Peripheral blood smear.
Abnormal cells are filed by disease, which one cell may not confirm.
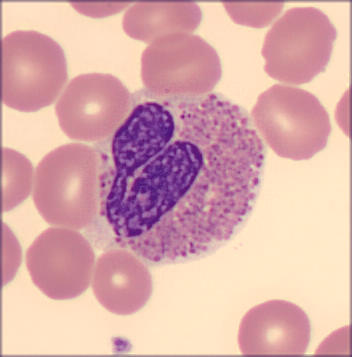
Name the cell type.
Eosinophil.